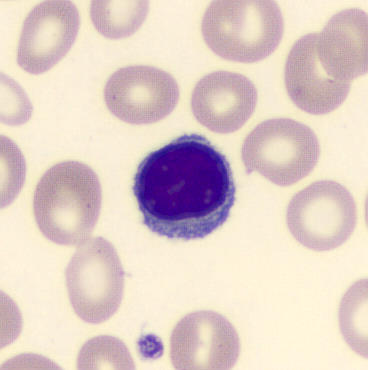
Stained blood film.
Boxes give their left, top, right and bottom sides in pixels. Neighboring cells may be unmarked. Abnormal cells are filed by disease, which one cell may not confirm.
left=129, top=131, right=239, bottom=242: lymphocyte